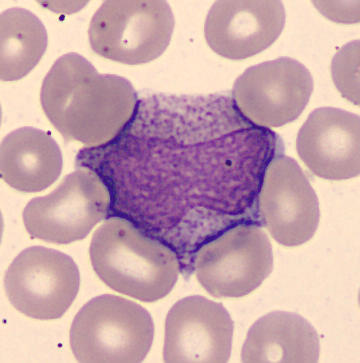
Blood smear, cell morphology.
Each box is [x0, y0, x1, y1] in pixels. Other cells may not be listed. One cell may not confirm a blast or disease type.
[73, 86, 284, 272]: promyelocyte